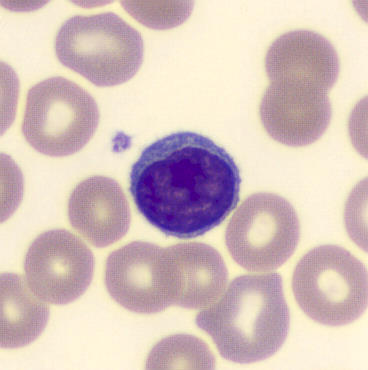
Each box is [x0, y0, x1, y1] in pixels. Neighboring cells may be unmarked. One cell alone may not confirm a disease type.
Stained blood film.
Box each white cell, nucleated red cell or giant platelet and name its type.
Lymphocyte: [129, 127, 243, 238]